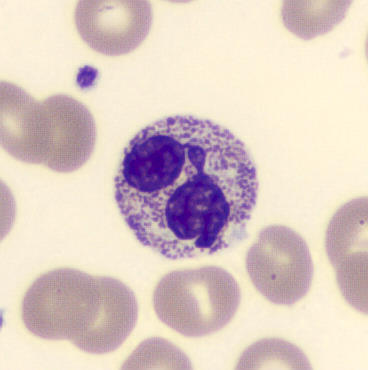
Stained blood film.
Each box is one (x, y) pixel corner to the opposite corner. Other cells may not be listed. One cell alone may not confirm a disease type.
Neutrophil: (112, 112) to (261, 263)